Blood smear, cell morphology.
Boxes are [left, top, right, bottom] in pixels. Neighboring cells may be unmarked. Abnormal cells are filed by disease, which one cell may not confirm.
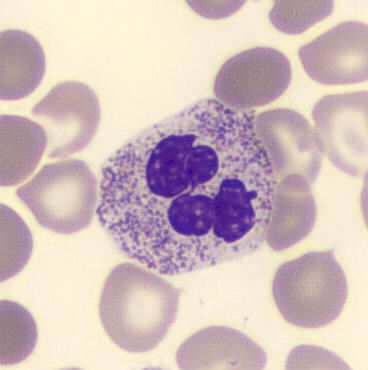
[95, 96, 279, 278]: neutrophil